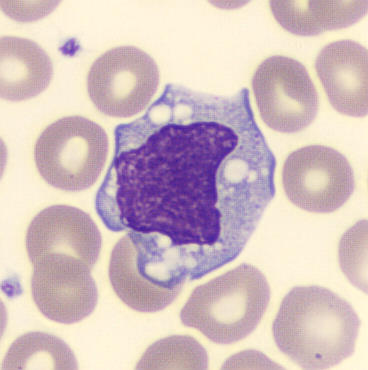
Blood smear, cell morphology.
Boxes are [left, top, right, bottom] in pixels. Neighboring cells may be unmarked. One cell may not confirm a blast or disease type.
Monocyte: [93, 81, 278, 286]